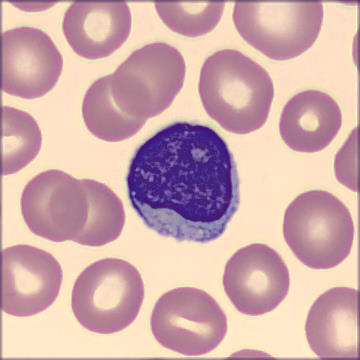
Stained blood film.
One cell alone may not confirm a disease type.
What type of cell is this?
The cell is a chronic lymphocytic leukemia cell.